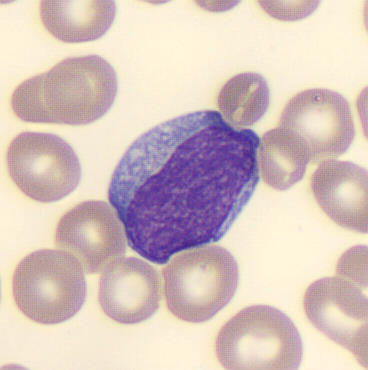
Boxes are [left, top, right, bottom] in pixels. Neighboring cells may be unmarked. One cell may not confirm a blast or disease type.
Microscope photo of a blood film.
Undifferentiated blast: [106, 108, 265, 266]